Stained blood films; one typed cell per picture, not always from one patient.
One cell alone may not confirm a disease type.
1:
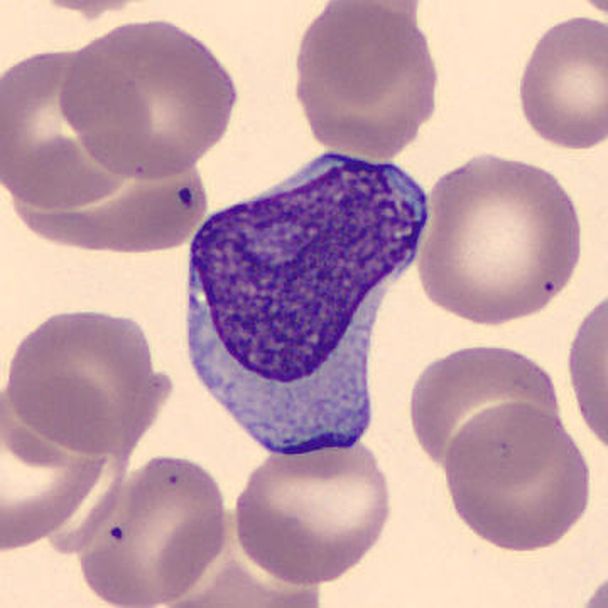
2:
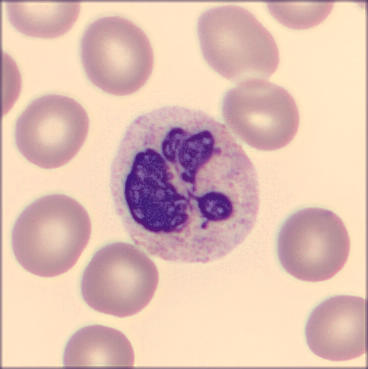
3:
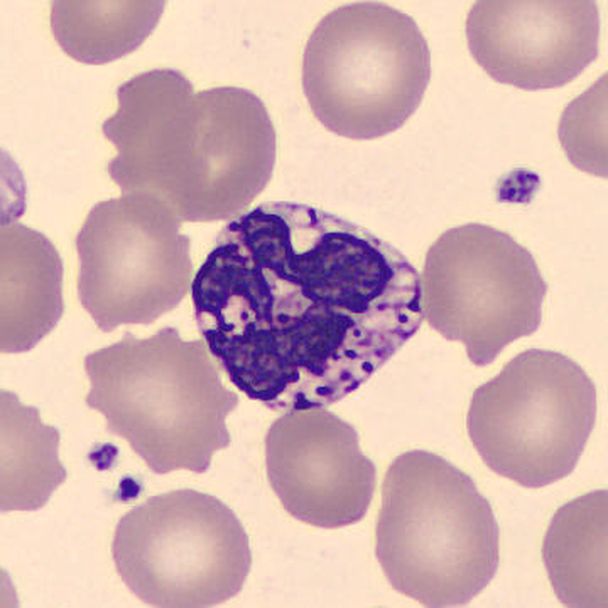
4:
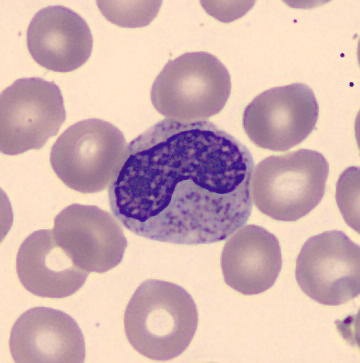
1: myeloblast
2: neutrophil
3: basophil
4: metamyelocyte